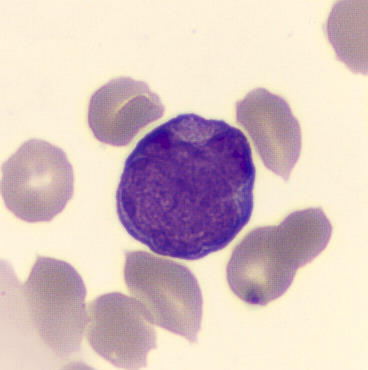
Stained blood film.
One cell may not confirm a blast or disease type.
This is an acute promyelocytic leukemia (AML-M3) cell.